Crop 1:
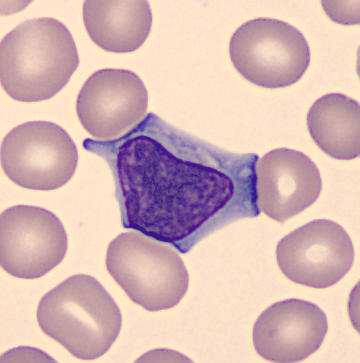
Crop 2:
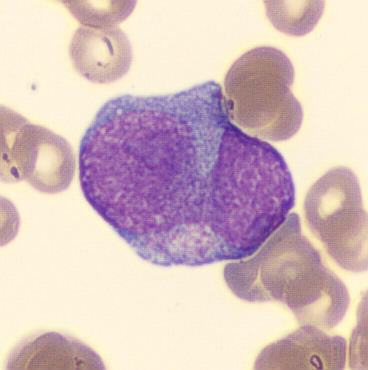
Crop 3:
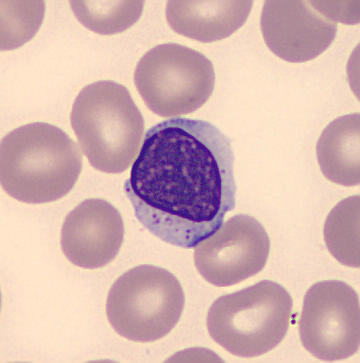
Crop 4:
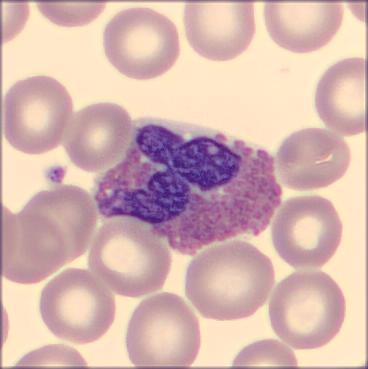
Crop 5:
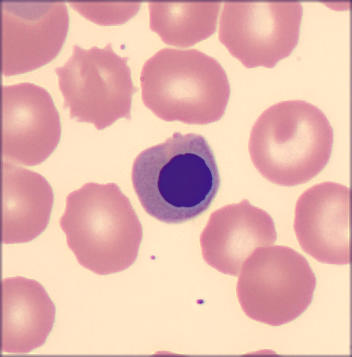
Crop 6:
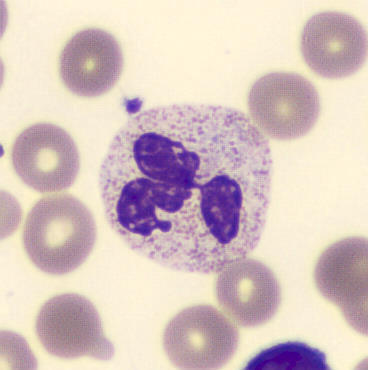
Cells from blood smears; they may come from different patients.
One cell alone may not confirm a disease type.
Crop 1: hyperbasophilic/activated lymphocyte
Crop 2: acute promyelocytic leukemia (AML-M3) cell
Crop 3: large granular lymphocyte
Crop 4: eosinophil
Crop 5: erythroblast
Crop 6: neutrophil